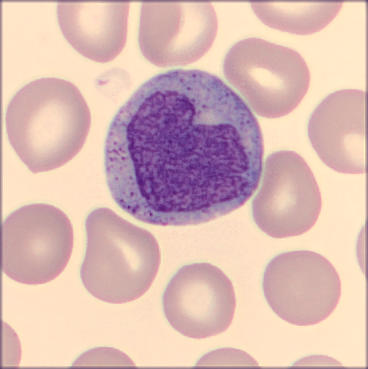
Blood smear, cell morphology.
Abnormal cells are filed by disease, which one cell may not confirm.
Monocyte.